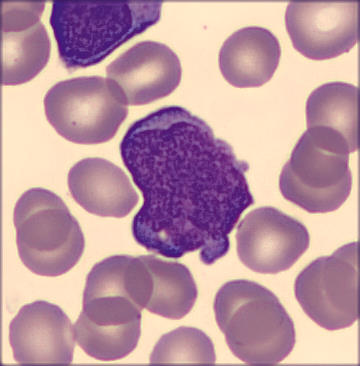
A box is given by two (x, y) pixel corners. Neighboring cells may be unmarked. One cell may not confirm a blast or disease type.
Stained blood film.
Acute promyelocytic leukemia (AML-M3) cell: (120, 105)-(254, 263)